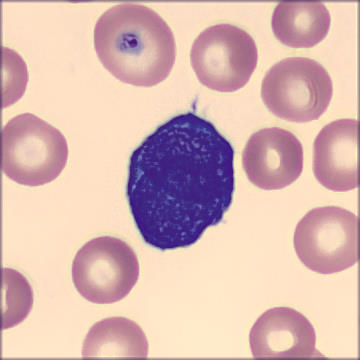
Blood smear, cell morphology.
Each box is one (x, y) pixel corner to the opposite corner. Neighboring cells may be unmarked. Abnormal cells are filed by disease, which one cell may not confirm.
Acute promyelocytic leukemia (AML-M3) cell: (125, 112) to (236, 251)